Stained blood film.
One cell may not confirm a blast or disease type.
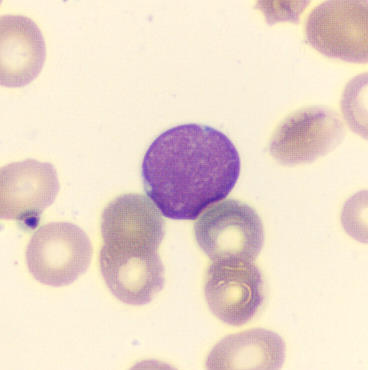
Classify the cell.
This is a lymphoblast.